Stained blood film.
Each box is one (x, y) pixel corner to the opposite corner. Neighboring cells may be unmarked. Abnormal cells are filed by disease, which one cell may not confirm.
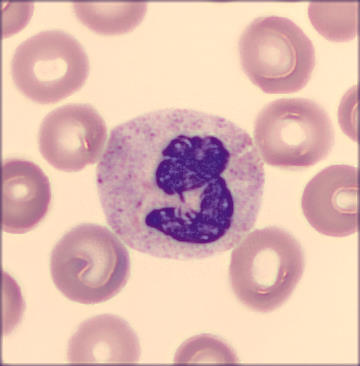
Neutrophil: (94, 105) to (263, 262)